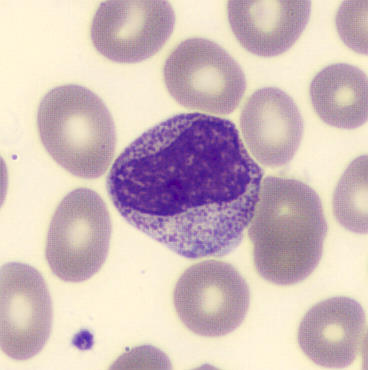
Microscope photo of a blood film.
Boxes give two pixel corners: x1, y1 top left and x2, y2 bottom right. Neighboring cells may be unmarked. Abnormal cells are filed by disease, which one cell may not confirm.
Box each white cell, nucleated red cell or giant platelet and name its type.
Metamyelocyte: x1=106 y1=107 x2=264 y2=259